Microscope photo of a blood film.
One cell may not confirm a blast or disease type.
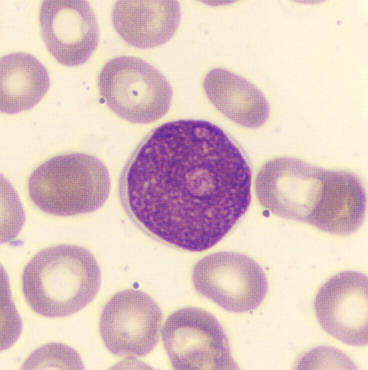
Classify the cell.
This is a lymphoblast.